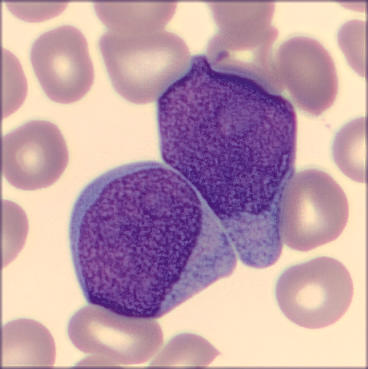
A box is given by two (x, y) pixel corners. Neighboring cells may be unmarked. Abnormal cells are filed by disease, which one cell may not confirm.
Microscope photo of a blood film.
Myeloblast: (66, 159)-(232, 320)
Myeloblast: (153, 49)-(299, 271)